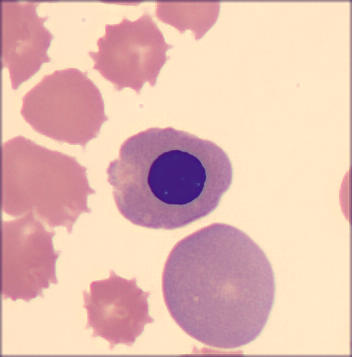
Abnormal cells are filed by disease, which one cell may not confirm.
Blood smear, cell morphology.
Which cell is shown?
Erythroblast.